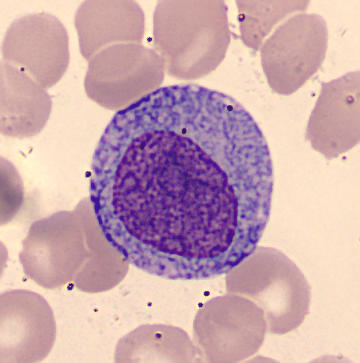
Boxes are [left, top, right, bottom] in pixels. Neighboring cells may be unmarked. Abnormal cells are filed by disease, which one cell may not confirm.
Peripheral blood smear.
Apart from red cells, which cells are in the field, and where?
Monoblast: [86, 77, 276, 283]